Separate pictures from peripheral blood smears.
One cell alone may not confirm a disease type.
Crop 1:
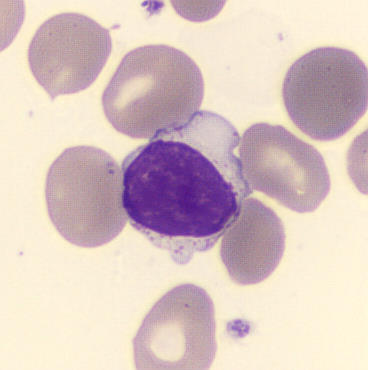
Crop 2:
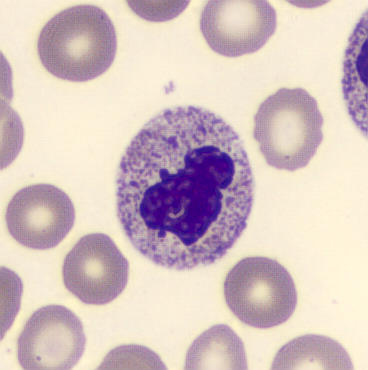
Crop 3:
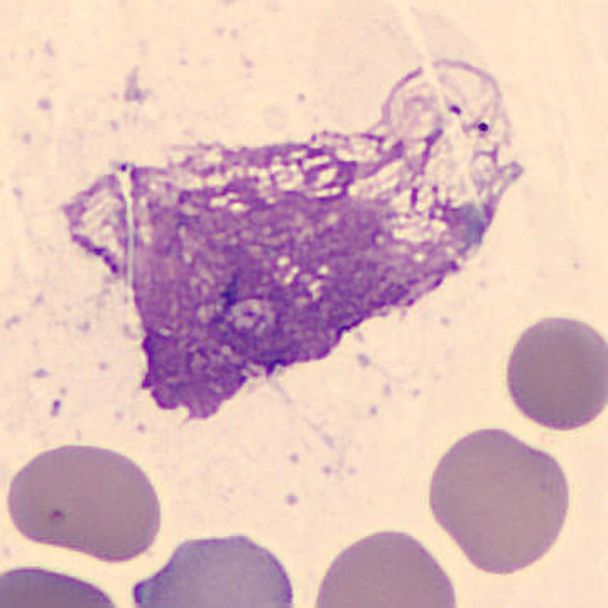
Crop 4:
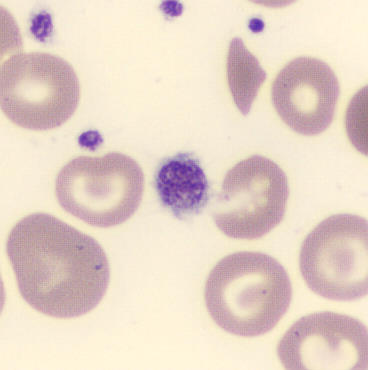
Crop 1: lymphocyte
Crop 2: neutrophil
Crop 3: lysed cell
Crop 4: giant platelet